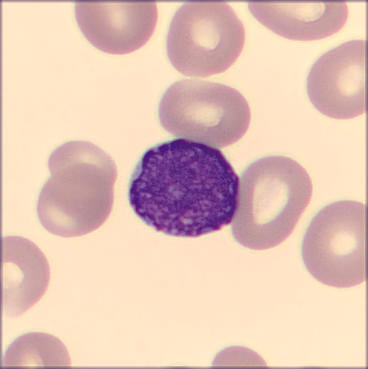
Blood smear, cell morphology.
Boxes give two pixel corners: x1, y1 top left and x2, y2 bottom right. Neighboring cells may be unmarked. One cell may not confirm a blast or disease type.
Lymphoblast: x1=127 y1=136 x2=240 y2=240